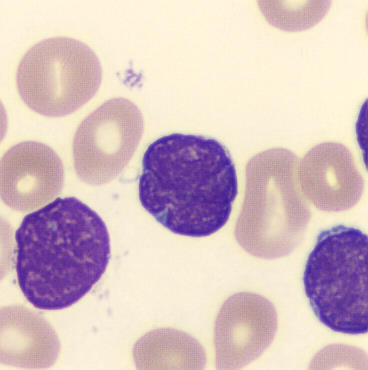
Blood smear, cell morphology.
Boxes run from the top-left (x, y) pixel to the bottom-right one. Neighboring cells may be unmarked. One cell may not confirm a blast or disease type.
Mantle cell lymphoma cell: (12, 194) to (112, 311)
Mantle cell lymphoma cell: (136, 129) to (240, 239)